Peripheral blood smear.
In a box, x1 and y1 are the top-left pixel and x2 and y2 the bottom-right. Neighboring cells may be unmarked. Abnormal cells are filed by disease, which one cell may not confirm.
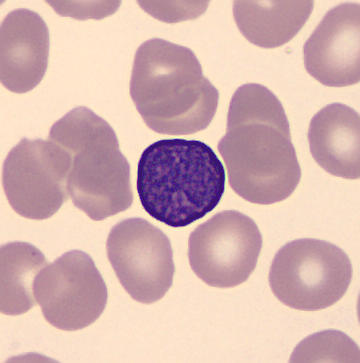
Follicular lymphoma cell: x1=134 y1=135 x2=224 y2=227